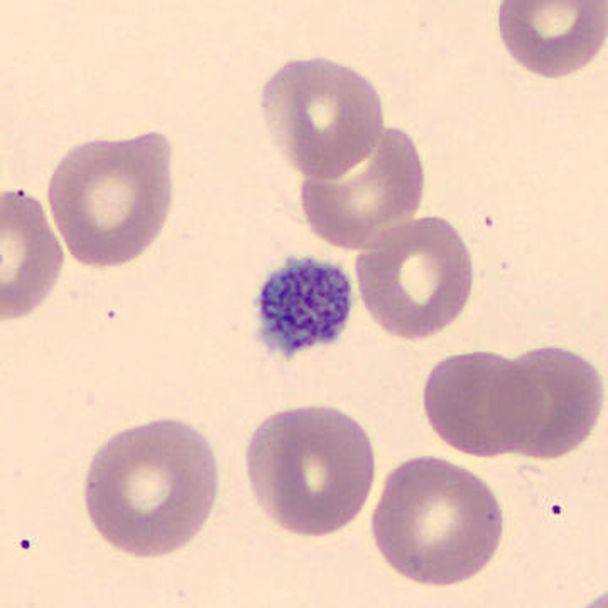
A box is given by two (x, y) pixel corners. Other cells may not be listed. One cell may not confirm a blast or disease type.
Stained blood film.
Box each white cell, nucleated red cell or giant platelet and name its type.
Giant platelet: (251, 255)-(354, 361)